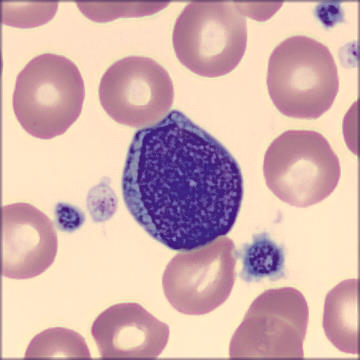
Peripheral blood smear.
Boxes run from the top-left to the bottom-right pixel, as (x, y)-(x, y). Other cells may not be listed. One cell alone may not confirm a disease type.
(120, 108)-(245, 252): myeloblast